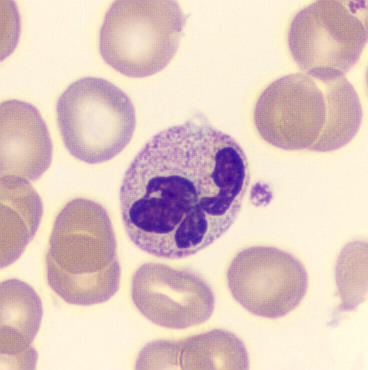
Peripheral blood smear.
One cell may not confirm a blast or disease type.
Classified as a neutrophil.